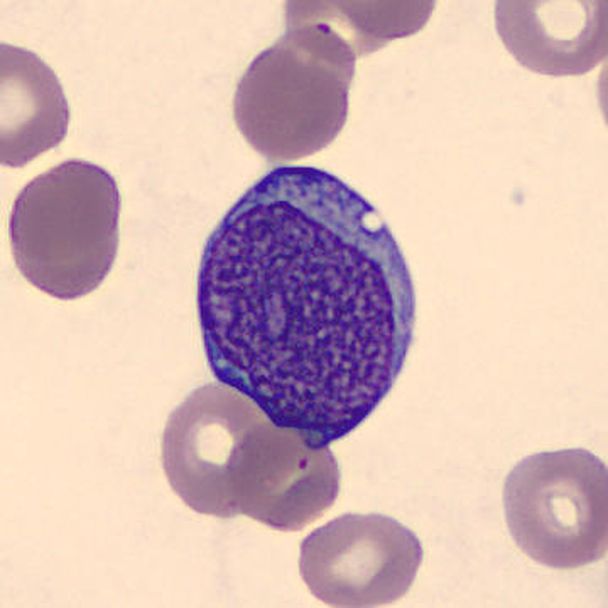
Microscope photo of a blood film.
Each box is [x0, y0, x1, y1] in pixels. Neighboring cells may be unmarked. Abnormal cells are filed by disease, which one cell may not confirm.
[191, 163, 425, 445]: myeloblast